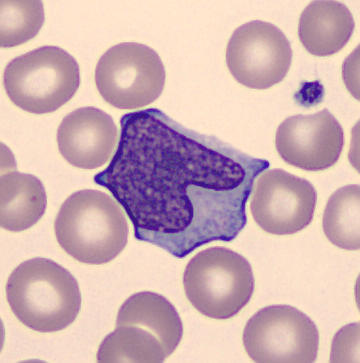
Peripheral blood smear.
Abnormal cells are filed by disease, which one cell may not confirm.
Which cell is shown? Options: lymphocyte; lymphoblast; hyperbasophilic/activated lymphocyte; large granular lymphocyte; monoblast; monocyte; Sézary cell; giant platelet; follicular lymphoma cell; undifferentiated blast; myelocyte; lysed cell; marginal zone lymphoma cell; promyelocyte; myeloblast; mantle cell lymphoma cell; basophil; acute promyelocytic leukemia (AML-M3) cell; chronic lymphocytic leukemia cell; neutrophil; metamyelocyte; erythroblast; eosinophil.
This is a hyperbasophilic/activated lymphocyte.